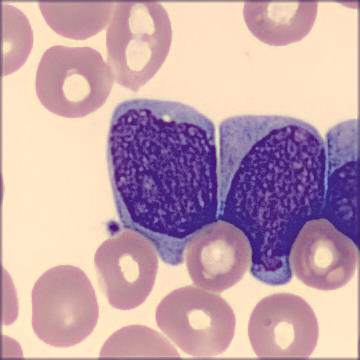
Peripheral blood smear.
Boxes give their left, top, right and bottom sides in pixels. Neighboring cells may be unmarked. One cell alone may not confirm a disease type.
left=106, top=97, right=218, bottom=266: undifferentiated blast
left=218, top=112, right=326, bottom=286: undifferentiated blast